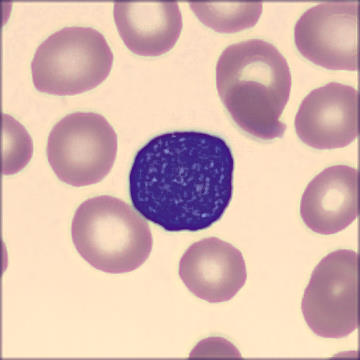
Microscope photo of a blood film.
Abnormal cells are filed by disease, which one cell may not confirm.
This is an undifferentiated blast.